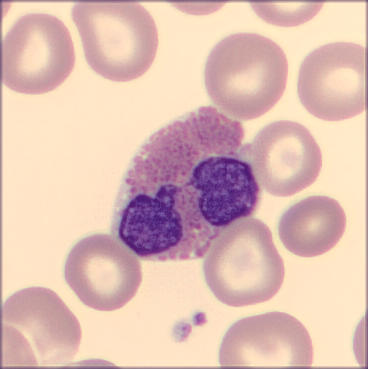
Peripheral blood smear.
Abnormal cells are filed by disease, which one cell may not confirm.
Eosinophil.